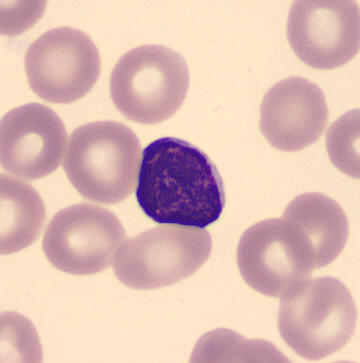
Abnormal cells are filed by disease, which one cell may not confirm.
Peripheral blood smear.
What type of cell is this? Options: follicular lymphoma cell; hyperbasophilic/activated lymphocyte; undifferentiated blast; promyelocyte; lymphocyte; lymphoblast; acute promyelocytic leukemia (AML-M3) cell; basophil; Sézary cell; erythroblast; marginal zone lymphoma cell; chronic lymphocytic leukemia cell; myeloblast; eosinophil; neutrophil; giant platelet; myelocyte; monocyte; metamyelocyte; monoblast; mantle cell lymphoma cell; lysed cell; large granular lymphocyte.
Chronic lymphocytic leukemia cell.